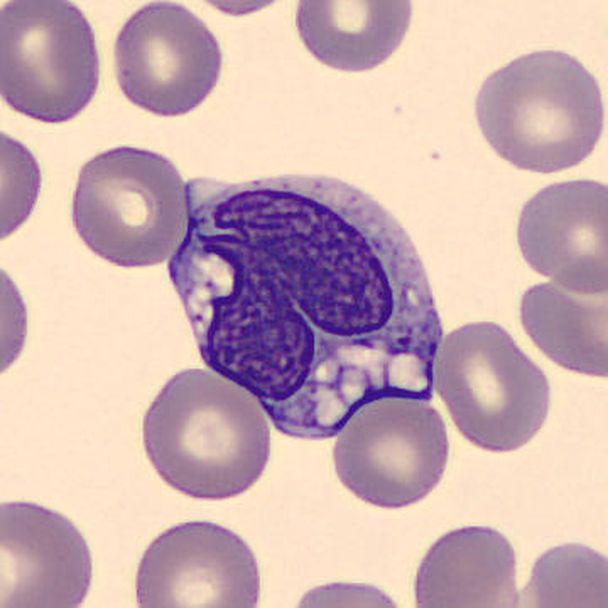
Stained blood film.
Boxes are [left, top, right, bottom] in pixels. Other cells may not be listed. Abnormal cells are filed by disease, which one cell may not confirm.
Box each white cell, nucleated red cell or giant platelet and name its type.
Monocyte: [166, 173, 444, 442]